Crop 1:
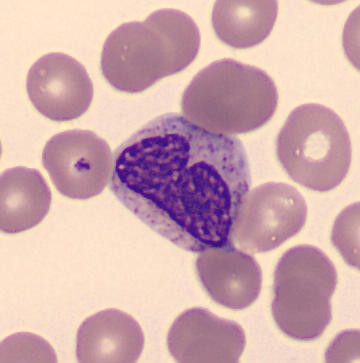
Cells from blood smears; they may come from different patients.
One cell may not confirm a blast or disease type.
Metamyelocyte.
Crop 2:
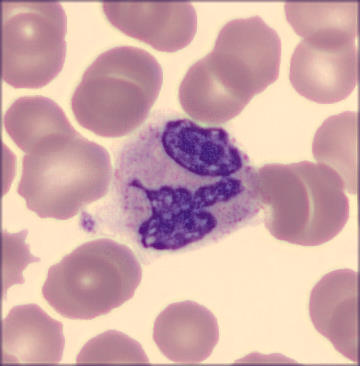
Neutrophil.
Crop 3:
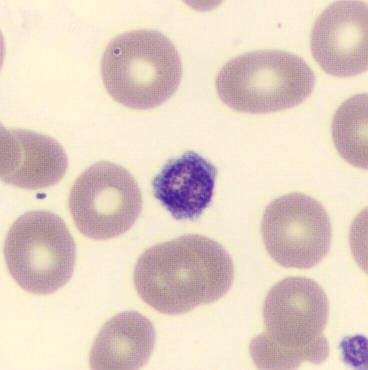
Giant platelet.
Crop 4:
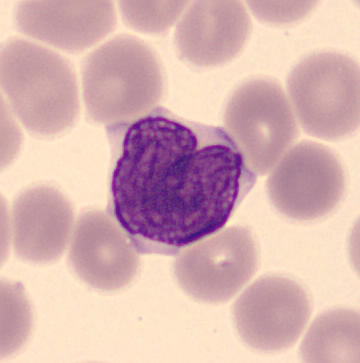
Sézary cell.
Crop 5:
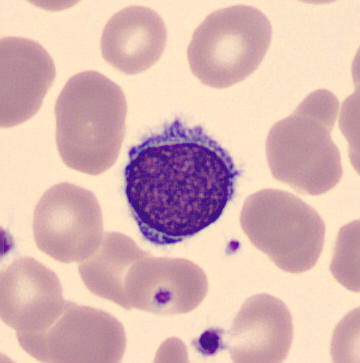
Marginal zone lymphoma cell.
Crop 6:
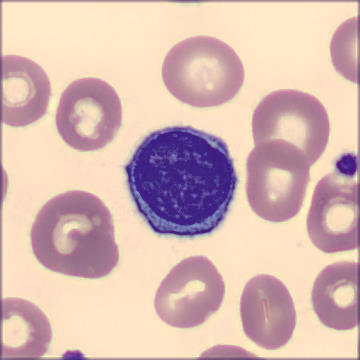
Lymphocyte.